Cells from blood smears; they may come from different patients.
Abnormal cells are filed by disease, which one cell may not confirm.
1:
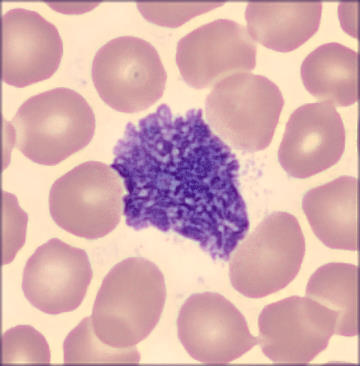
Lysed cell.
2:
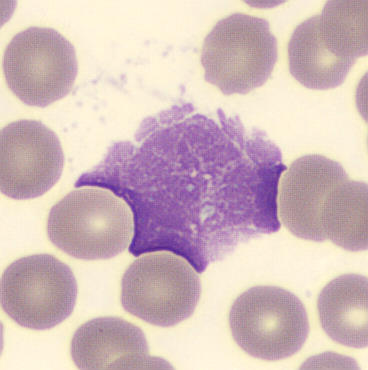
Lysed cell.